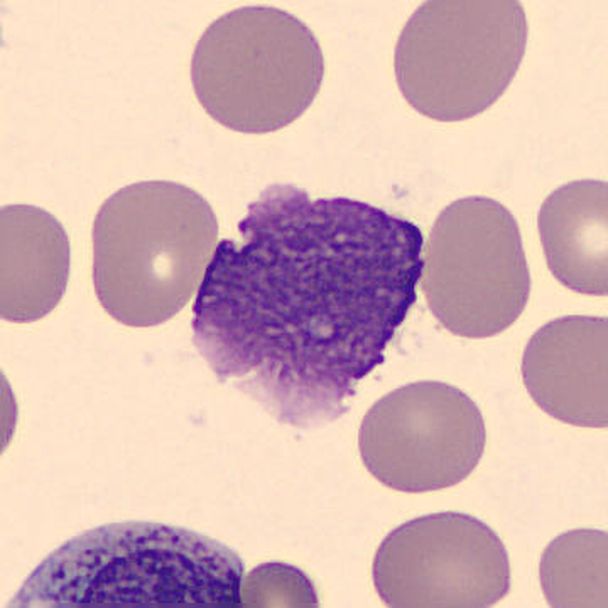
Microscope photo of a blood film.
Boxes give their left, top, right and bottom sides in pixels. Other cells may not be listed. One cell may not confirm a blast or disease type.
left=190, top=182, right=428, bottom=429: lysed cell